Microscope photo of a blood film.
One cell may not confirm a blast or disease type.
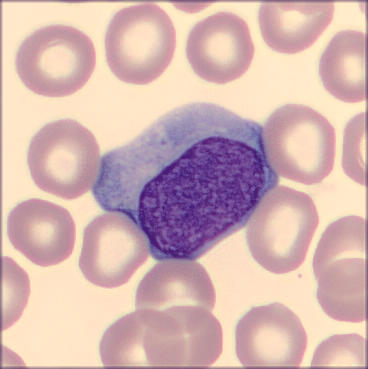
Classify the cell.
Hyperbasophilic/activated lymphocyte.